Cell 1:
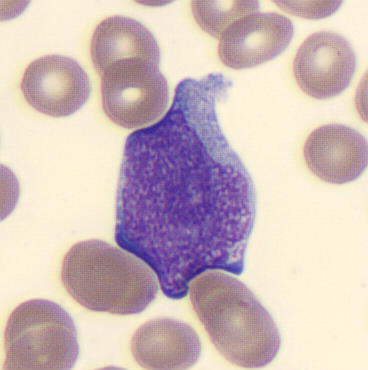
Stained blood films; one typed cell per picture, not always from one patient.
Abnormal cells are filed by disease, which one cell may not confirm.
Myeloblast.
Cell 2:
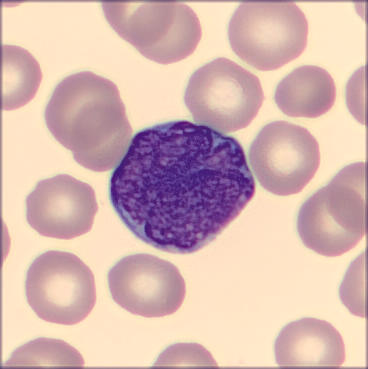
Lymphoblast.